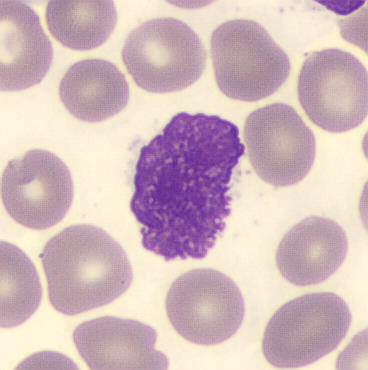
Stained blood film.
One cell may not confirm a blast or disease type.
Lysed cell.